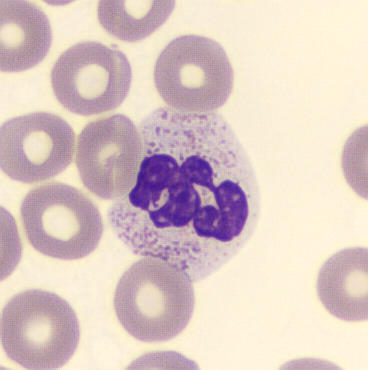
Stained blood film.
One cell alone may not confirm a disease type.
The cell is a neutrophil.